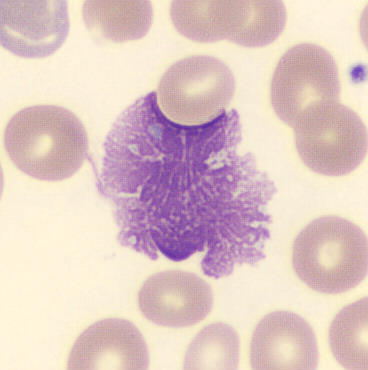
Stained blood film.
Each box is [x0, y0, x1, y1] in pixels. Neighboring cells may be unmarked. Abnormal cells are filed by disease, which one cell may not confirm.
[90, 87, 273, 277]: lysed cell